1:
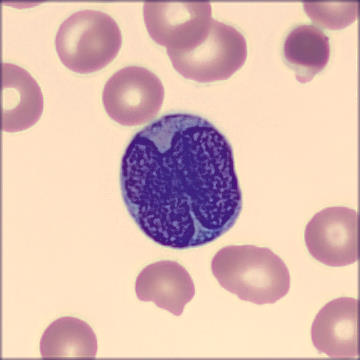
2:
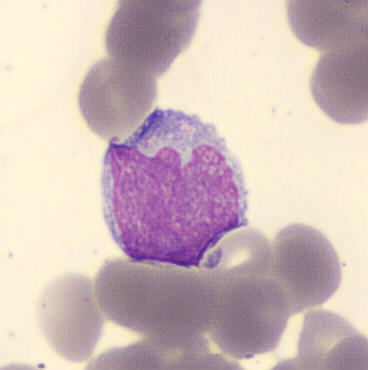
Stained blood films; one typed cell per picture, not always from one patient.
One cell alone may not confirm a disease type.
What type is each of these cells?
1: acute promyelocytic leukemia (AML-M3) cell
2: monoblast